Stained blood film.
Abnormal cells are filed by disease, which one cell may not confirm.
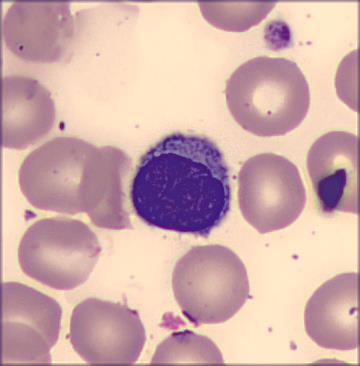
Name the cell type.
The cell is a large granular lymphocyte.